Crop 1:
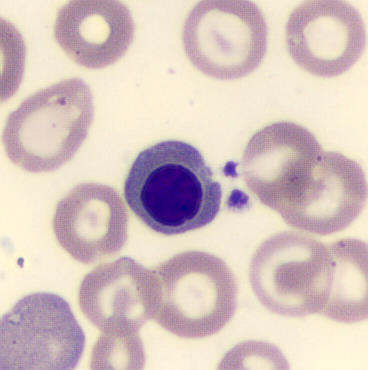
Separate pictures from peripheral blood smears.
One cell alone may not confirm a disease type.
Erythroblast.
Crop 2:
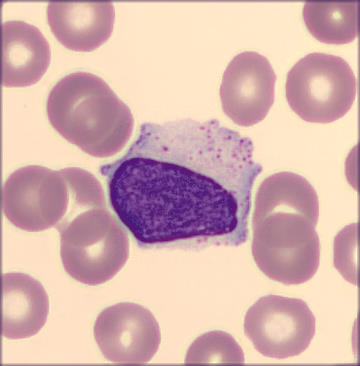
Large granular lymphocyte.
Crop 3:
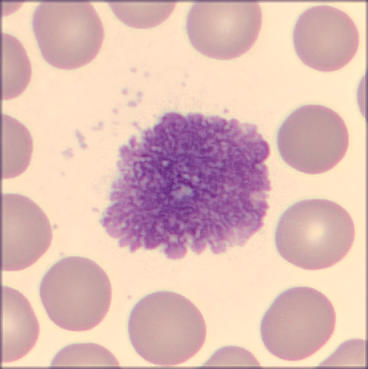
Lysed cell.
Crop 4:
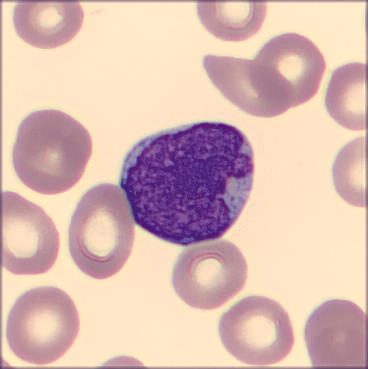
Lymphoblast.